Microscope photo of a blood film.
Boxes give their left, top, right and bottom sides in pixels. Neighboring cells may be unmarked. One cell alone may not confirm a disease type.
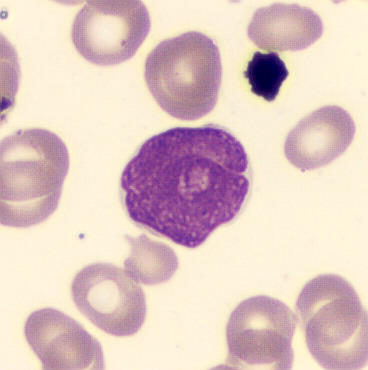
Lymphoblast: left=118, top=122, right=256, bottom=249